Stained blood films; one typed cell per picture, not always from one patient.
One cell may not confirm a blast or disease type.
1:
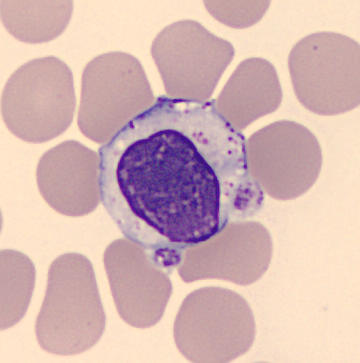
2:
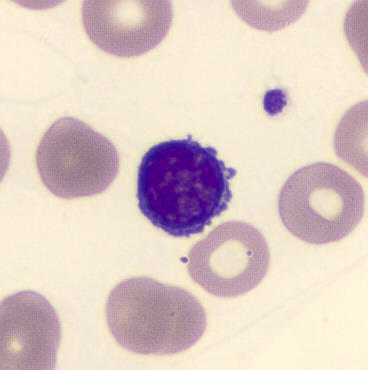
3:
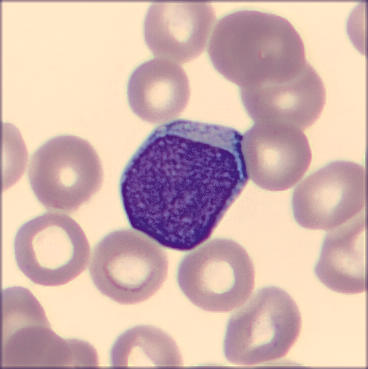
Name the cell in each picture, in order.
1: large granular lymphocyte
2: lymphocyte
3: myeloblast